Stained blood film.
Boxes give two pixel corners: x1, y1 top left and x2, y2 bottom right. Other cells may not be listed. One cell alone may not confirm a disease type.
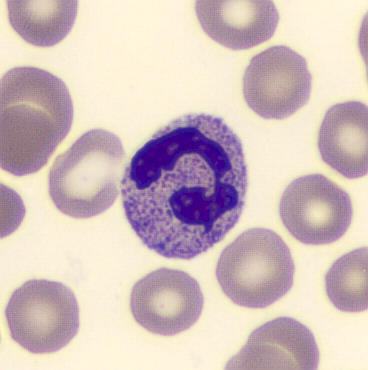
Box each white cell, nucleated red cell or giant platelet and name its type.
Neutrophil: x1=121 y1=109 x2=253 y2=262